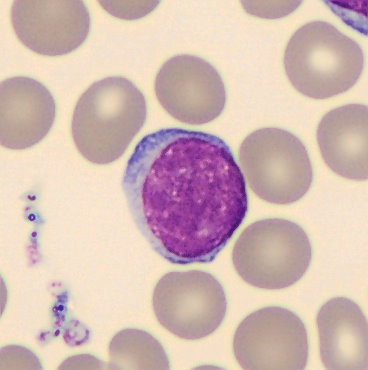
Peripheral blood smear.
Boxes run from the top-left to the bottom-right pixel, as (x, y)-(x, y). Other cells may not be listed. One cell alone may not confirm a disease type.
(121, 124)-(249, 266): chronic lymphocytic leukemia cell
(307, 0)-(368, 39): chronic lymphocytic leukemia cell